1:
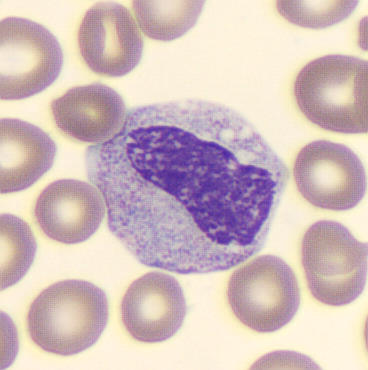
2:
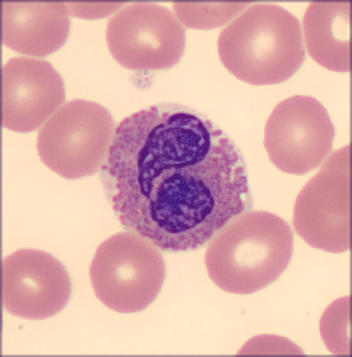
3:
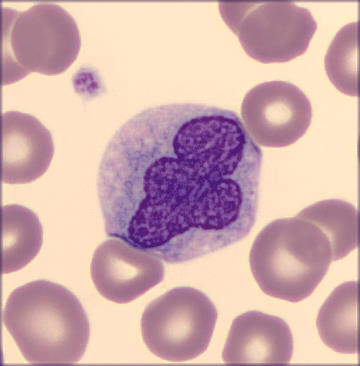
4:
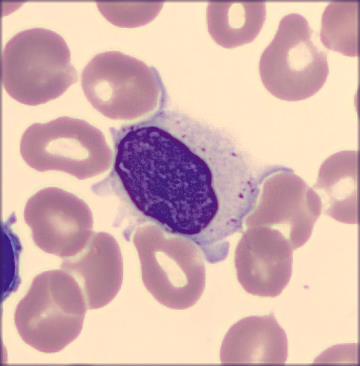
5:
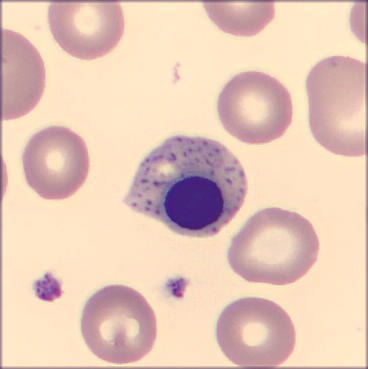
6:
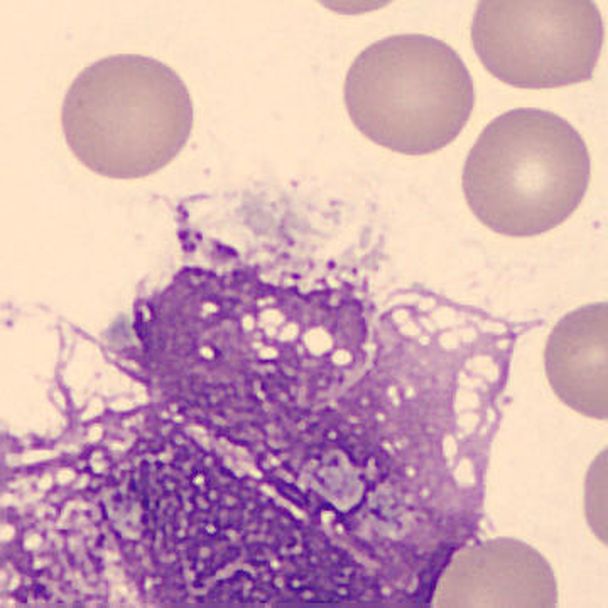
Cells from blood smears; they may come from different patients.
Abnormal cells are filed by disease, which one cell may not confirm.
1: metamyelocyte
2: eosinophil
3: monocyte
4: large granular lymphocyte
5: erythroblast
6: lysed cell